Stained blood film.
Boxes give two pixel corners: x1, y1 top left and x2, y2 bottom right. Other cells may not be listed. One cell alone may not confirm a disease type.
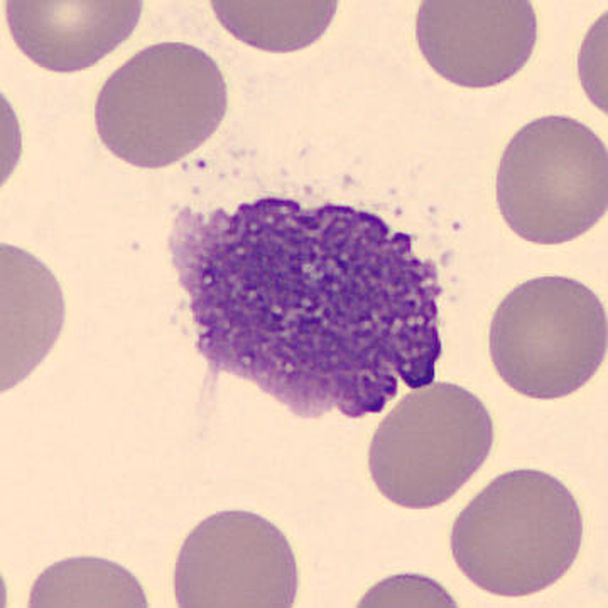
Lysed cell: x1=169 y1=185 x2=446 y2=421